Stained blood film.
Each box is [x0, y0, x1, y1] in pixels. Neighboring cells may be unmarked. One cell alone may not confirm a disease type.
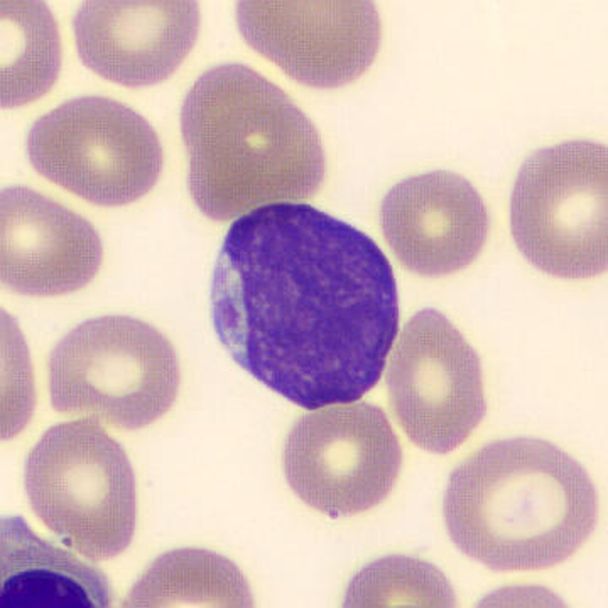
Myeloblast: [206, 197, 404, 409]